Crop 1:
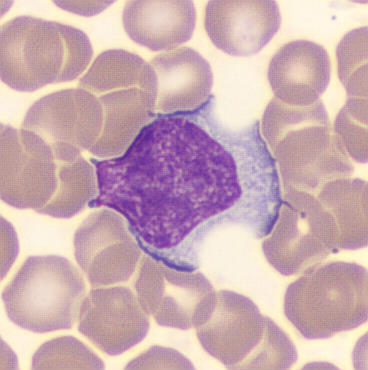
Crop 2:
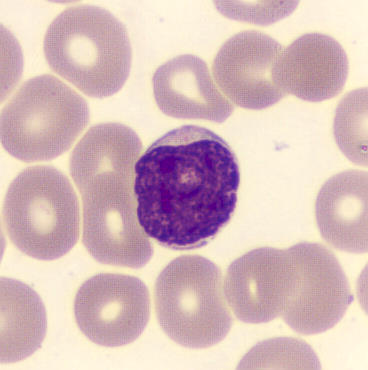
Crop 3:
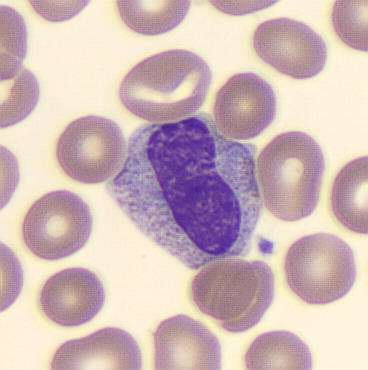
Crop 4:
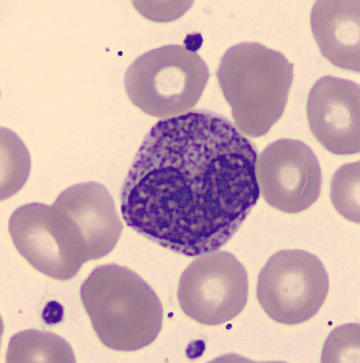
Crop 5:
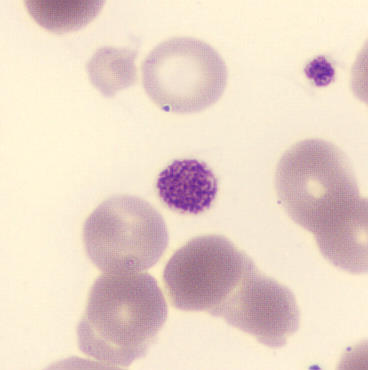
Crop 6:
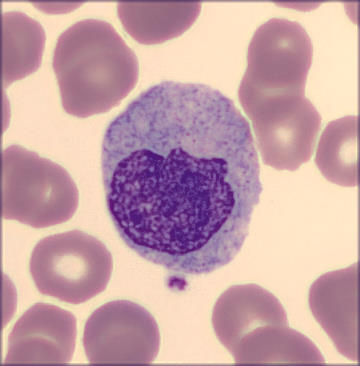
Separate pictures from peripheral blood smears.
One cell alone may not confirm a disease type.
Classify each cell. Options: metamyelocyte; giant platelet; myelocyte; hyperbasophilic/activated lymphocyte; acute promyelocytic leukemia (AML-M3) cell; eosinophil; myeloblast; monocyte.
Crop 1: hyperbasophilic/activated lymphocyte
Crop 2: myeloblast
Crop 3: metamyelocyte
Crop 4: metamyelocyte
Crop 5: giant platelet
Crop 6: monocyte